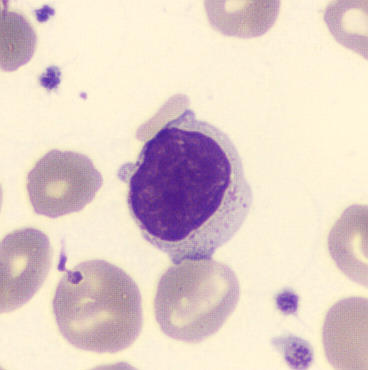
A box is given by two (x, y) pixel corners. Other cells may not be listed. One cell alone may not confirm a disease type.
Peripheral blood smear.
Large granular lymphocyte: (122, 99)-(253, 262)